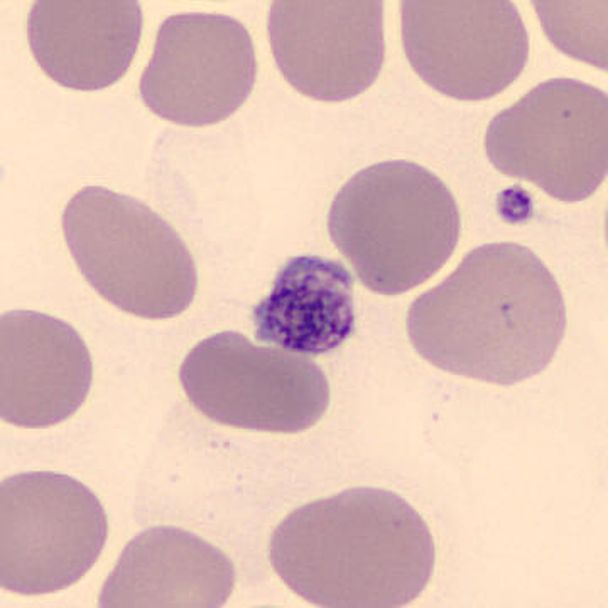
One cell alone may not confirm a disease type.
Microscope photo of a blood film.
Giant platelet.